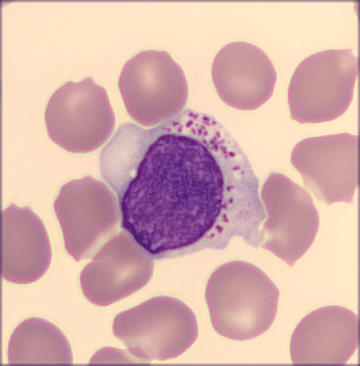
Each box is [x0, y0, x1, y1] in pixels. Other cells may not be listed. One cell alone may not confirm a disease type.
Stained blood film.
Large granular lymphocyte: [113, 108, 261, 260]